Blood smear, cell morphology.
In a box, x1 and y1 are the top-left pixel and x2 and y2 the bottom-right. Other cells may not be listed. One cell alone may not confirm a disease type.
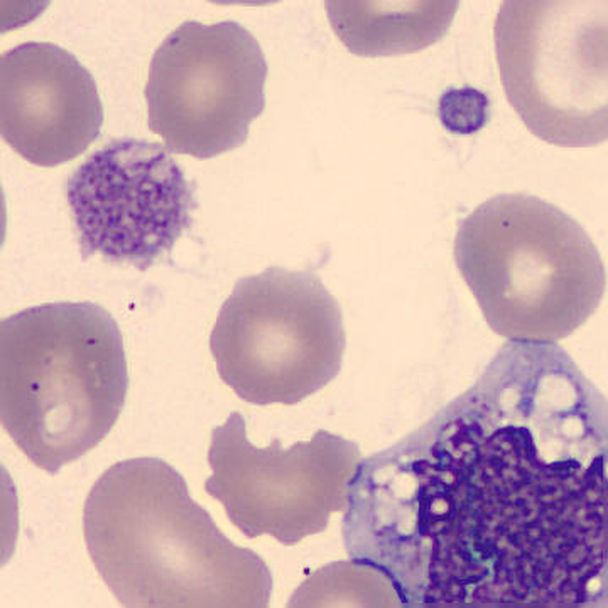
Giant platelet: x1=63 y1=139 x2=196 y2=268